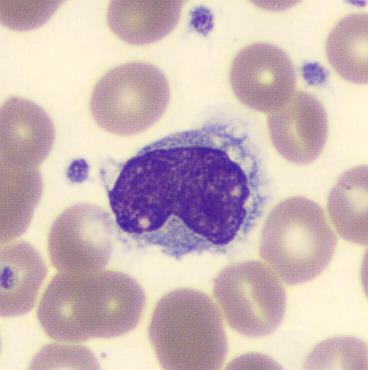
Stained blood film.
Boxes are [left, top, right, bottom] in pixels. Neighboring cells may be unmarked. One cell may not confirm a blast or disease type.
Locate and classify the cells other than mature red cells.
Monocyte: [106, 119, 269, 261]